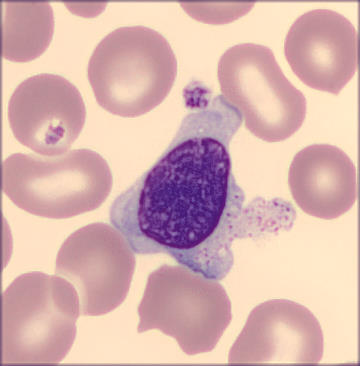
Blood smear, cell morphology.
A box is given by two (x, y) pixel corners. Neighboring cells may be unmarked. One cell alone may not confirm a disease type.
Large granular lymphocyte: (112, 91)-(247, 283)